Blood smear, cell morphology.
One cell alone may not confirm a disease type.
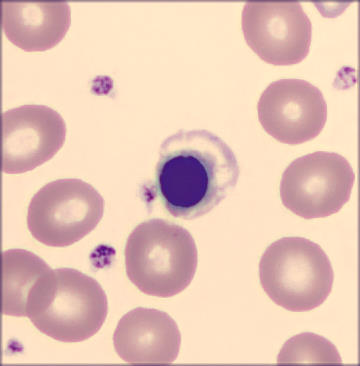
Erythroblast.